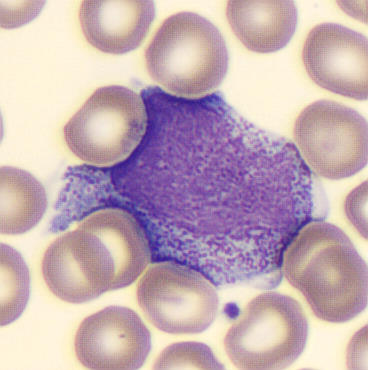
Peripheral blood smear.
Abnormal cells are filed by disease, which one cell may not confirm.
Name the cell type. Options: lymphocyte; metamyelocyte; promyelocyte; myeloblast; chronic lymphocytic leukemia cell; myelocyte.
This is a promyelocyte.